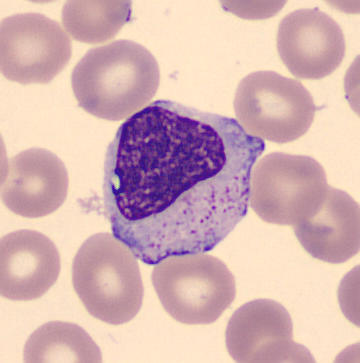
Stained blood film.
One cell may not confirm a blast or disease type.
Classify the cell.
The cell is a large granular lymphocyte.